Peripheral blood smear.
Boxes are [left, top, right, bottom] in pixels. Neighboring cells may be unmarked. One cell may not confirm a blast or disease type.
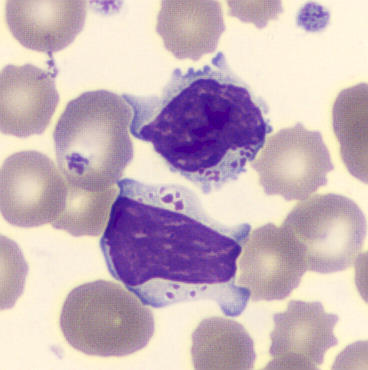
[98, 179, 245, 310]: large granular lymphocyte
[138, 54, 272, 188]: large granular lymphocyte